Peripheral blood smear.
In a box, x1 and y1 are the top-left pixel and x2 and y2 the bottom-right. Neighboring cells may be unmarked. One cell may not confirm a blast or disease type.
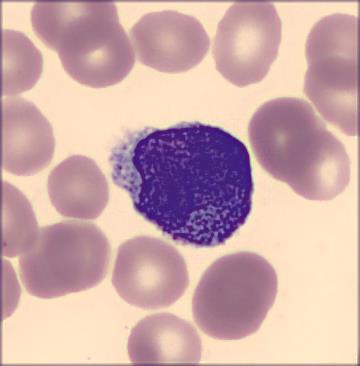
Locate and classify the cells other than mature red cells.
Acute promyelocytic leukemia (AML-M3) cell: x1=111 y1=118 x2=255 y2=248